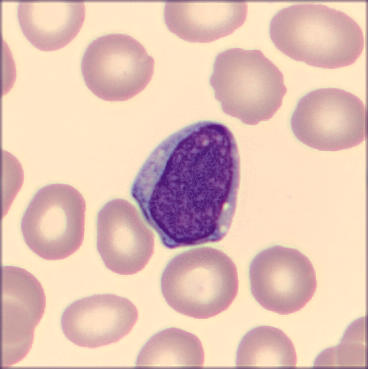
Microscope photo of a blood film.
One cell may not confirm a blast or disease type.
Cell type: lymphocyte.